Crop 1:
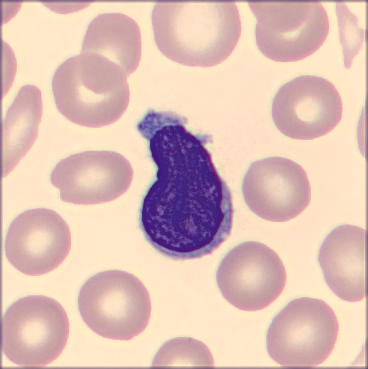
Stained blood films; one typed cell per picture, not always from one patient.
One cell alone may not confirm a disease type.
Sézary cell.
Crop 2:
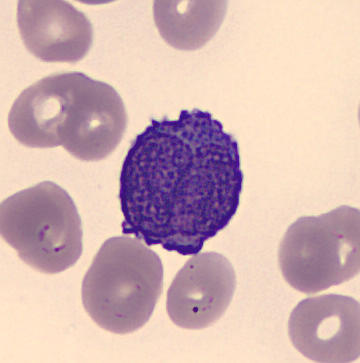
Acute promyelocytic leukemia (AML-M3) cell.